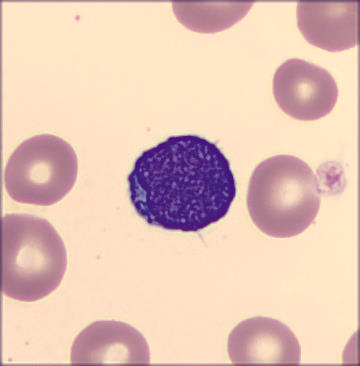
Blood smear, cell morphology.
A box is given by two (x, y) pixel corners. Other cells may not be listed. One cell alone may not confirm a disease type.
Lymphoblast: (125, 132)-(237, 233)